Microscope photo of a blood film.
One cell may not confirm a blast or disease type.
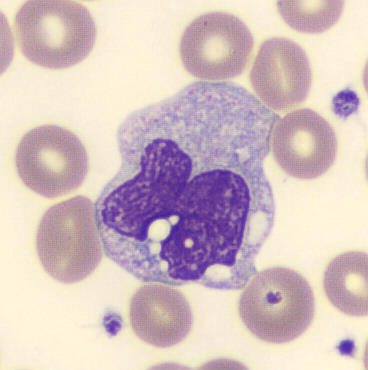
Classified as a monocyte.